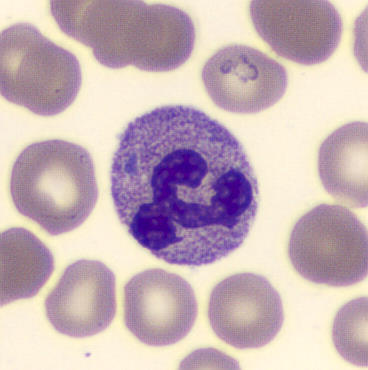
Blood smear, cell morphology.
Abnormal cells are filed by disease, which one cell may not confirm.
This is a neutrophil.